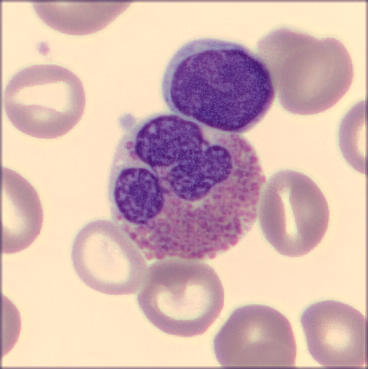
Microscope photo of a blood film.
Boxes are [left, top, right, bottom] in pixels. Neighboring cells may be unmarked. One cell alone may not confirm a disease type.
[106, 113, 265, 262]: eosinophil
[166, 34, 277, 114]: lymphocyte